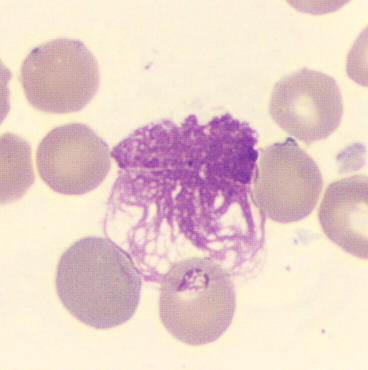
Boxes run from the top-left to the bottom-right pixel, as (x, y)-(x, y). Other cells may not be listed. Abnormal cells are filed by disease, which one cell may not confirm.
Blood smear, cell morphology.
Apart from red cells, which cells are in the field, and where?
Lysed cell: (99, 108)-(265, 300)